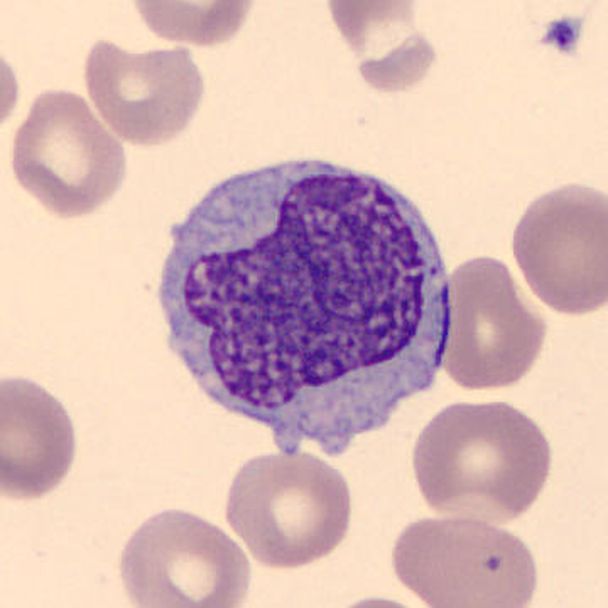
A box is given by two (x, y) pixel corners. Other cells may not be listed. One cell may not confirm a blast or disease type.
Blood smear, cell morphology.
Monoblast: (155, 155)-(454, 458)